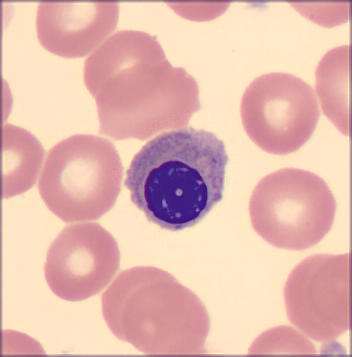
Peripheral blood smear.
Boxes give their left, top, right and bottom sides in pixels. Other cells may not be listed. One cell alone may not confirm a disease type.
Erythroblast: left=126, top=127, right=229, bottom=231